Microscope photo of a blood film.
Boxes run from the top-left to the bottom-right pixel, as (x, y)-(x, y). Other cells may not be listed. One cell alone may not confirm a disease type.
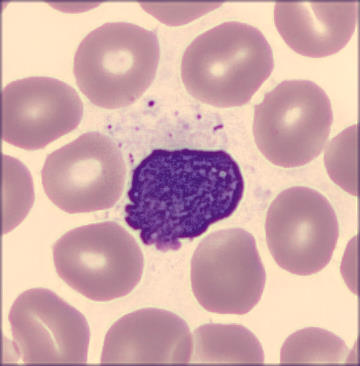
Lysed cell: (124, 143)-(243, 251)